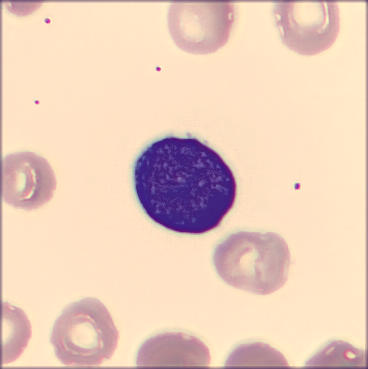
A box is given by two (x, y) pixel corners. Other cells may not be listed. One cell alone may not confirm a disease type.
Blood smear, cell morphology.
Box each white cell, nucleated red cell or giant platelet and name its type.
Lymphoblast: (130, 131)-(238, 235)